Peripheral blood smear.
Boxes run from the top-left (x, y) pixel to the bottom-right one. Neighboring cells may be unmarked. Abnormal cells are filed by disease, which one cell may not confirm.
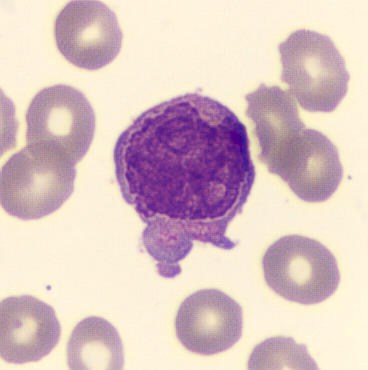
Acute promyelocytic leukemia (AML-M3) cell: (112, 88) to (256, 271)